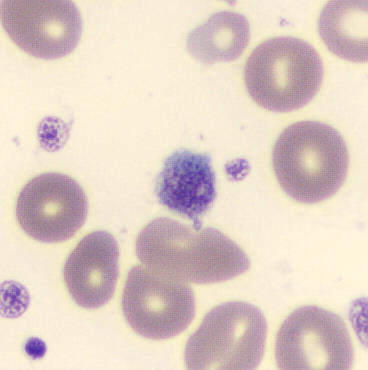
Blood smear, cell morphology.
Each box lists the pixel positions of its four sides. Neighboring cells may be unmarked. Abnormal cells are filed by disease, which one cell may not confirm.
Giant platelet: left=153, top=145, right=219, bottom=218